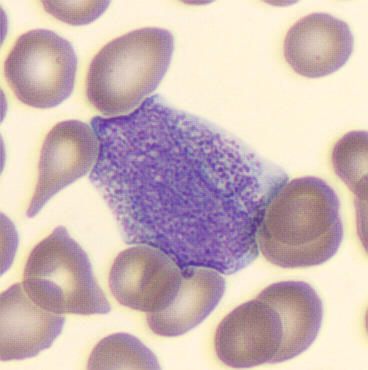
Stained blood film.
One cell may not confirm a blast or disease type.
Classified as a promyelocyte.